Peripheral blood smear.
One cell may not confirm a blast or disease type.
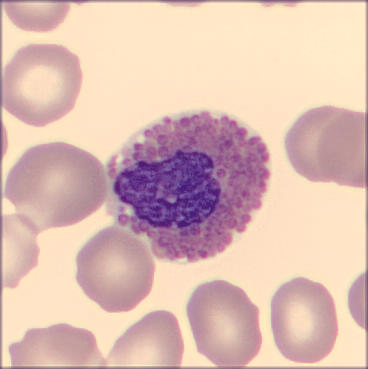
Eosinophil.